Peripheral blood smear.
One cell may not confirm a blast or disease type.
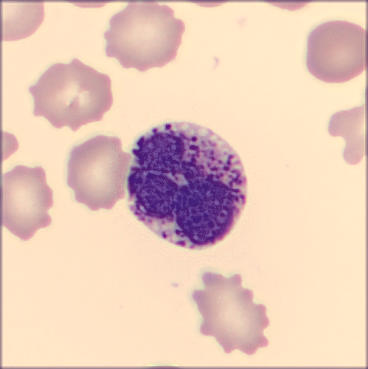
Basophil.